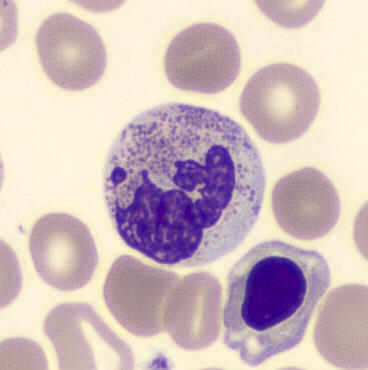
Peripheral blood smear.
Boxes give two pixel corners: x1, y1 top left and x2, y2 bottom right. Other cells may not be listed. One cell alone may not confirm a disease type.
x1=100 y1=100 x2=268 y2=270: neutrophil
x1=221 y1=236 x2=330 y2=367: erythroblast